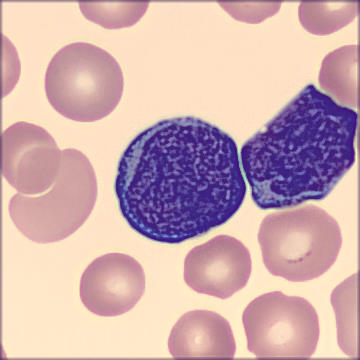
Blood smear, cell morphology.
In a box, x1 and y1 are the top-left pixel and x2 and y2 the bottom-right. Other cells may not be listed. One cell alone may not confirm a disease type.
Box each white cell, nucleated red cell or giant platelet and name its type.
Lymphoblast: x1=114 y1=112 x2=246 y2=246
Lymphoblast: x1=239 y1=83 x2=356 y2=210